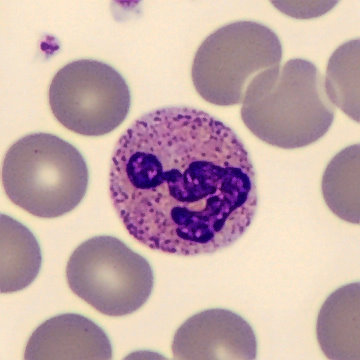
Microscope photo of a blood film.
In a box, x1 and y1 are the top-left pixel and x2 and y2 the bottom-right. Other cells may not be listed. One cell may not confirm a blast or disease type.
x1=106 y1=104 x2=261 y2=259: neutrophil